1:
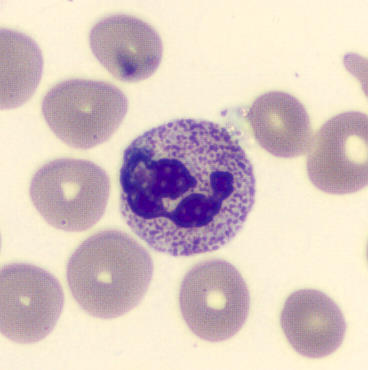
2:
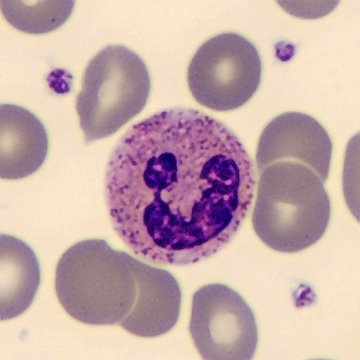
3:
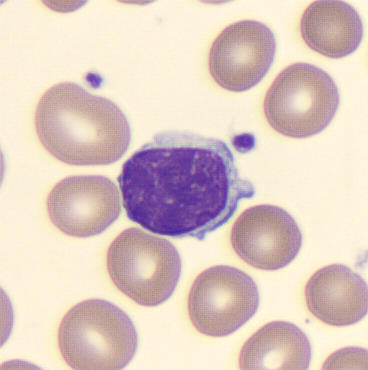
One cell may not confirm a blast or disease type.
Separate pictures from peripheral blood smears.
1: neutrophil
2: neutrophil
3: chronic lymphocytic leukemia cell